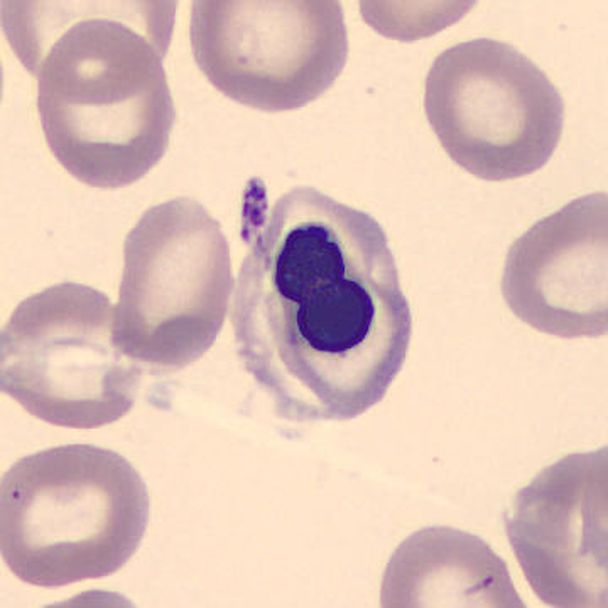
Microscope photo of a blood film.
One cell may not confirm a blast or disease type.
Erythroblast.